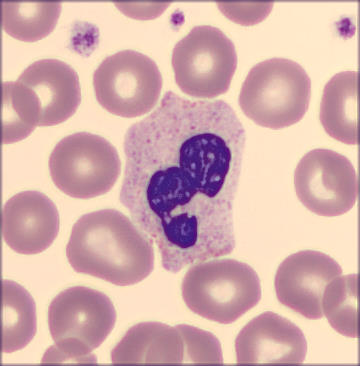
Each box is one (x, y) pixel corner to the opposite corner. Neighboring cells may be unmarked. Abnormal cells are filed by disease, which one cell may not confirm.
Stained blood film.
Neutrophil: (118, 91) to (247, 272)